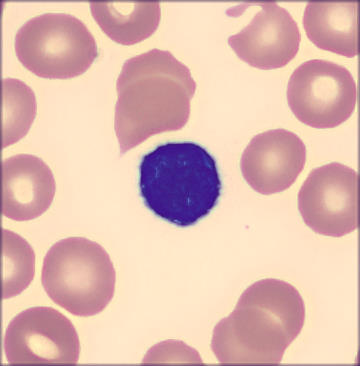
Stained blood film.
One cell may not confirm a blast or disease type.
This is a lymphocyte.